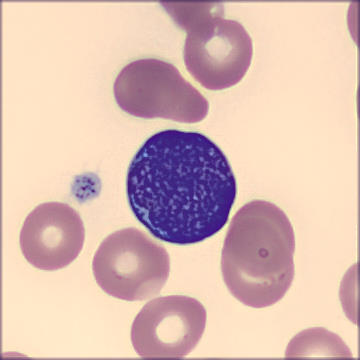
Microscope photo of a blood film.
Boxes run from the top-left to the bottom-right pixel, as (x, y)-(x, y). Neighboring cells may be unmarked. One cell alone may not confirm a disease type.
(125, 127)-(237, 245): undifferentiated blast